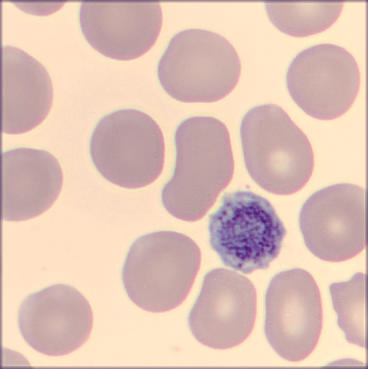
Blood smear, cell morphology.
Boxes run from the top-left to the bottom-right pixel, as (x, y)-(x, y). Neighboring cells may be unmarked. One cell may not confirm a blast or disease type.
(206, 190)-(287, 273): giant platelet